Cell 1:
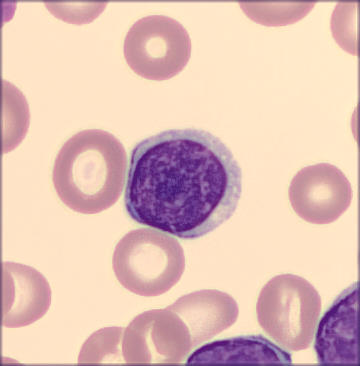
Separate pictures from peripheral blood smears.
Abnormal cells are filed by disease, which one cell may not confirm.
Chronic lymphocytic leukemia cell.
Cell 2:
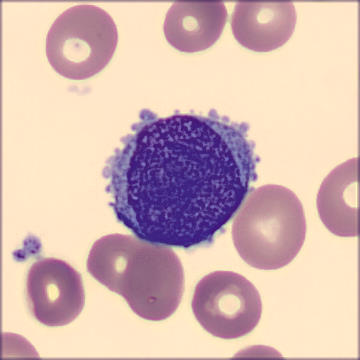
Acute promyelocytic leukemia (AML-M3) cell.
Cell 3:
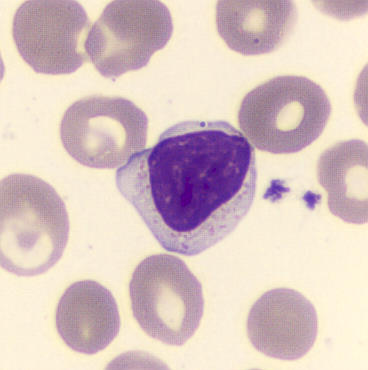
Large granular lymphocyte.